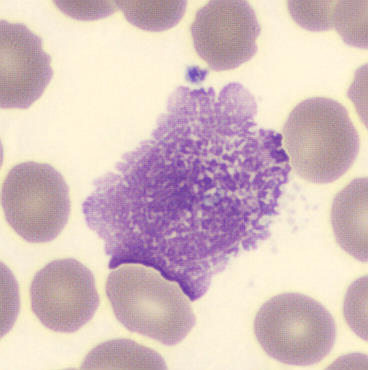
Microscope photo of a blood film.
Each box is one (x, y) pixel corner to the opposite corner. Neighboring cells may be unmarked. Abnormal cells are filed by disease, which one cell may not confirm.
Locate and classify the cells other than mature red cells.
Lysed cell: (83, 74) to (291, 302)